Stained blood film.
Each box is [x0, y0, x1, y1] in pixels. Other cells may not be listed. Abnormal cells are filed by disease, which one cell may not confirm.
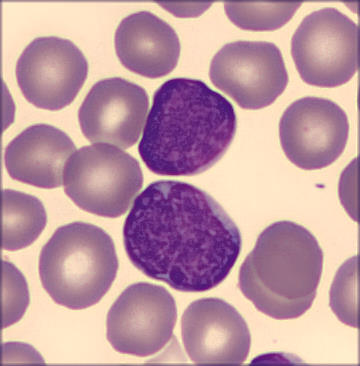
[124, 178, 240, 291]: follicular lymphoma cell
[138, 76, 237, 177]: follicular lymphoma cell